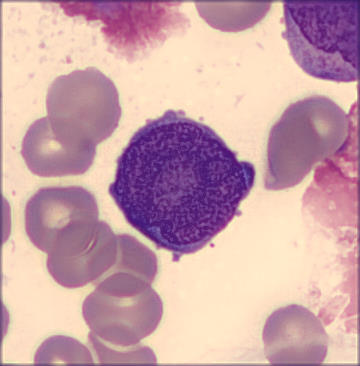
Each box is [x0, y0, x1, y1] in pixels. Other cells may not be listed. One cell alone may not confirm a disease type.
Blood smear, cell morphology.
[108, 107, 254, 254]: acute promyelocytic leukemia (AML-M3) cell